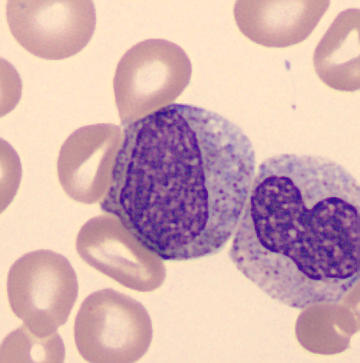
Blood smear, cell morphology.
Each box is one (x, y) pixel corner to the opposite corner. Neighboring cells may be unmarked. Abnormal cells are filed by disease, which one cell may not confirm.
Myelocyte: (99, 101) to (253, 263)